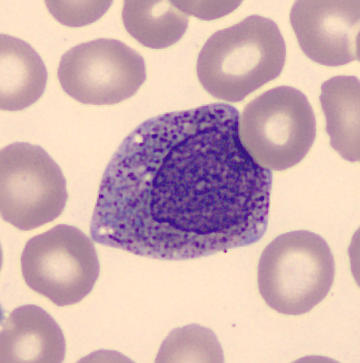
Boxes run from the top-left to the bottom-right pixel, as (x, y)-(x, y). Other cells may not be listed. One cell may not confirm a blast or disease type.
Stained blood film.
Myelocyte: (88, 101)-(274, 264)